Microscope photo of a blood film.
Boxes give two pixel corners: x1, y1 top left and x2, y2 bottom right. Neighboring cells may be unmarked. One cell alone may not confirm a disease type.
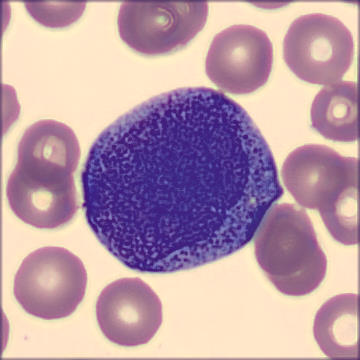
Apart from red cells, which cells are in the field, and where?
Acute promyelocytic leukemia (AML-M3) cell: x1=81 y1=85 x2=279 y2=276